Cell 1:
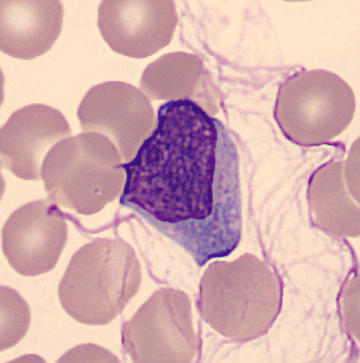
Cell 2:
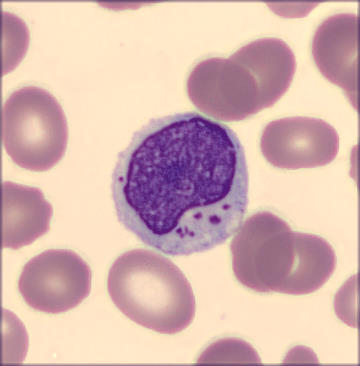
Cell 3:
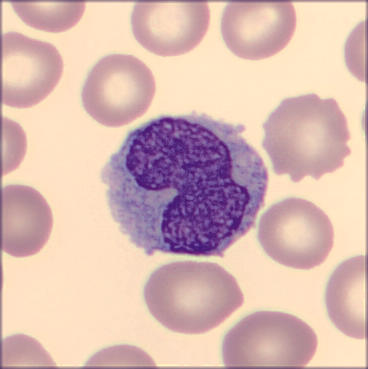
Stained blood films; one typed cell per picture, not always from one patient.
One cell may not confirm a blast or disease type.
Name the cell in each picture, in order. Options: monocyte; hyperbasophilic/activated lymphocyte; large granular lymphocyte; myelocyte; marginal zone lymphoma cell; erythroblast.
Cell 1: hyperbasophilic/activated lymphocyte
Cell 2: large granular lymphocyte
Cell 3: monocyte